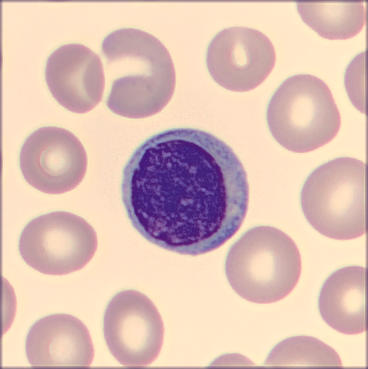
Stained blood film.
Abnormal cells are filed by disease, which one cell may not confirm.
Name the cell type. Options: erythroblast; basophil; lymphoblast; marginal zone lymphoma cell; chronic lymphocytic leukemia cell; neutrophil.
Chronic lymphocytic leukemia cell.